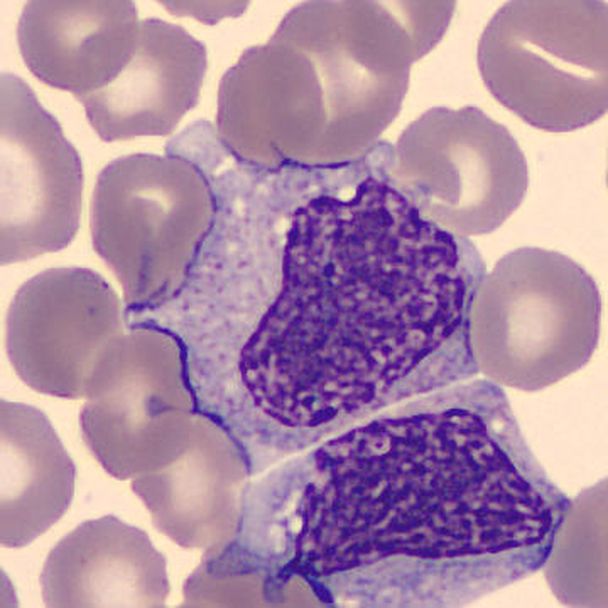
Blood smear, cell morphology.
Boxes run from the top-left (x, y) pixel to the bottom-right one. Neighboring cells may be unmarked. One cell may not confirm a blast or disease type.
Myeloblast: (148, 124) to (492, 496)
Myeloblast: (226, 381) to (570, 607)